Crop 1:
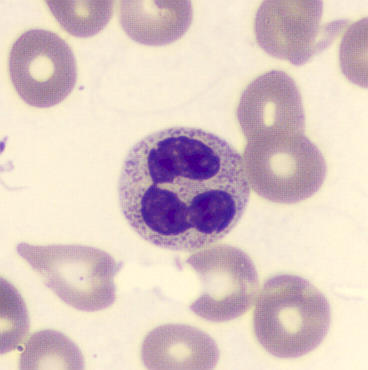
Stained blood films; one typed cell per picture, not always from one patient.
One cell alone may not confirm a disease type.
Neutrophil.
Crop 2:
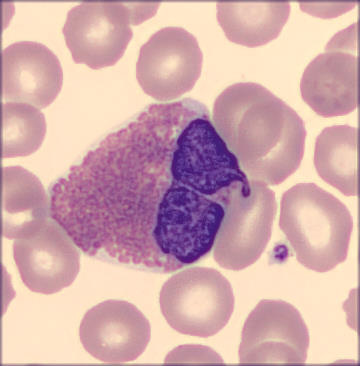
Eosinophil.
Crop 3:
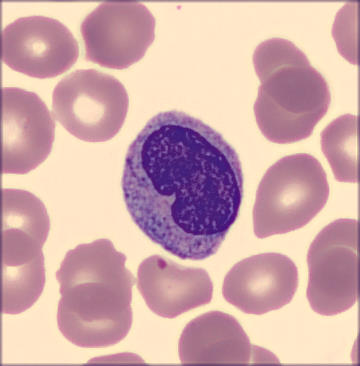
Metamyelocyte.